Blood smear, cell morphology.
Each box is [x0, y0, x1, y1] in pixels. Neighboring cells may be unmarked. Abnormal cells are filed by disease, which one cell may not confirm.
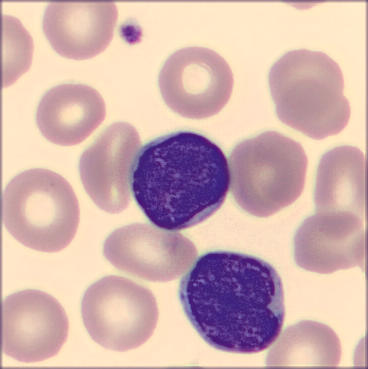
[128, 127, 230, 231]: chronic lymphocytic leukemia cell
[180, 247, 284, 354]: chronic lymphocytic leukemia cell